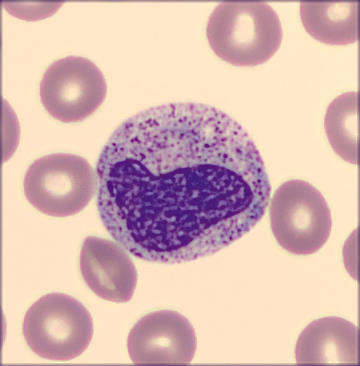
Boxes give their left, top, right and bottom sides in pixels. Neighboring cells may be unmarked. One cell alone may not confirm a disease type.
Stained blood film.
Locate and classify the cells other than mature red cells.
Metamyelocyte: left=93, top=98, right=272, bottom=267